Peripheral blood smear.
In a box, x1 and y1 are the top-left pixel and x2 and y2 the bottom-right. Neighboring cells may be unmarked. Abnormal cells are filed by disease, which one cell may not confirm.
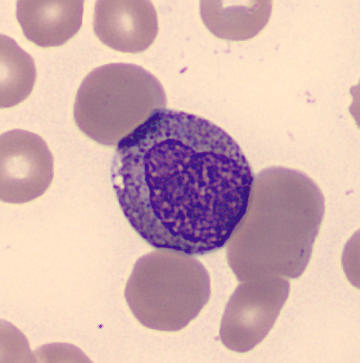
x1=109 y1=107 x2=254 y2=256: myelocyte